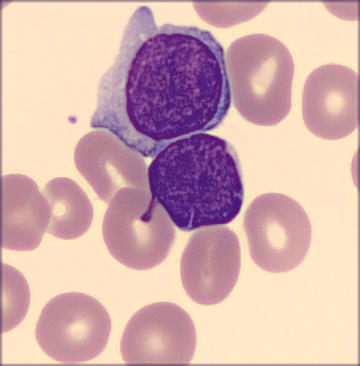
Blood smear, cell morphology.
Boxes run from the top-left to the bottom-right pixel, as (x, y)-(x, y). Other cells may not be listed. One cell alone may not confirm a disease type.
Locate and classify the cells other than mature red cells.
Lymphocyte: (102, 12)-(258, 126)
Follicular lymphoma cell: (146, 130)-(243, 231)